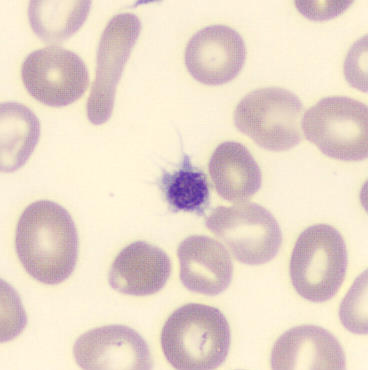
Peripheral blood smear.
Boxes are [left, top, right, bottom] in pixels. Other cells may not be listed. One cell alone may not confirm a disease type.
Giant platelet: [158, 165, 209, 216]